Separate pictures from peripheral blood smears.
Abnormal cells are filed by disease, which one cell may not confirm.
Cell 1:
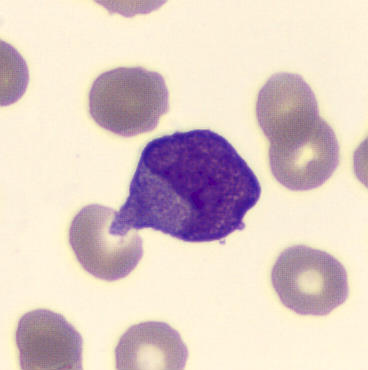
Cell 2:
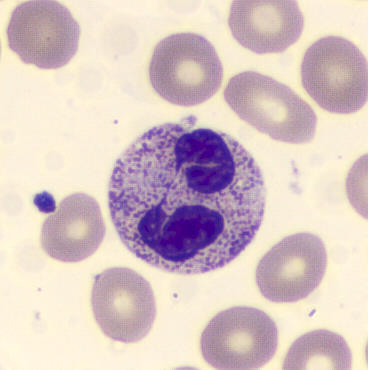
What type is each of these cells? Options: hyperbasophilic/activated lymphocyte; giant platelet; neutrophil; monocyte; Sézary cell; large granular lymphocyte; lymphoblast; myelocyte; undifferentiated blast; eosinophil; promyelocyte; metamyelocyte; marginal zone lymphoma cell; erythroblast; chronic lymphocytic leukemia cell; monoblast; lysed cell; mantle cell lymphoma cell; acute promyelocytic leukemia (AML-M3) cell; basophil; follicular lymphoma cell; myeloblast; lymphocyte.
Cell 1: acute promyelocytic leukemia (AML-M3) cell
Cell 2: neutrophil